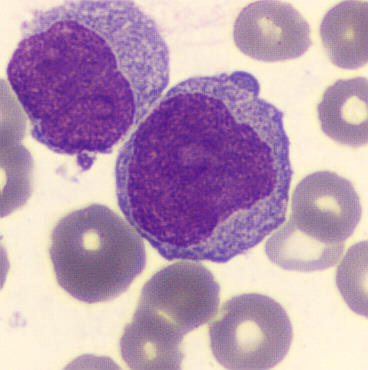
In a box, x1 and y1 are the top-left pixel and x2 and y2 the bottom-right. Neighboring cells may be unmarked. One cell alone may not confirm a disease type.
Microscope photo of a blood film.
x1=5 y1=0 x2=170 y2=143: monoblast
x1=108 y1=74 x2=287 y2=269: monoblast